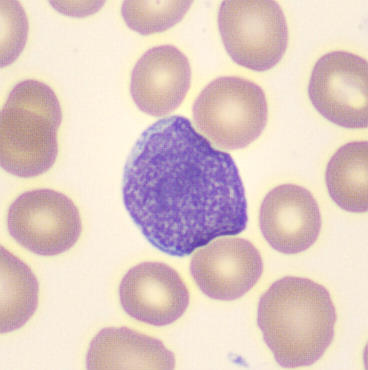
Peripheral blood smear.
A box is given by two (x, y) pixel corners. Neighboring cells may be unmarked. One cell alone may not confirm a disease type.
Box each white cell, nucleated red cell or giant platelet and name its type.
Undifferentiated blast: (117, 106)-(250, 260)